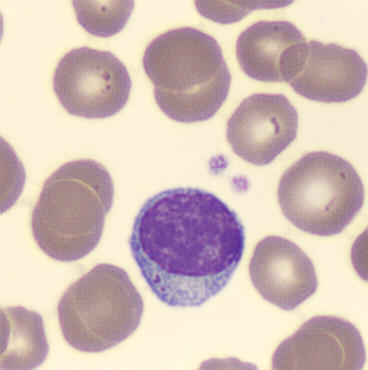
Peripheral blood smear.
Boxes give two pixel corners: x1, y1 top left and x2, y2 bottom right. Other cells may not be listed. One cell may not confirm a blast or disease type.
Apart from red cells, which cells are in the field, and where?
Large granular lymphocyte: x1=126 y1=182 x2=248 y2=311